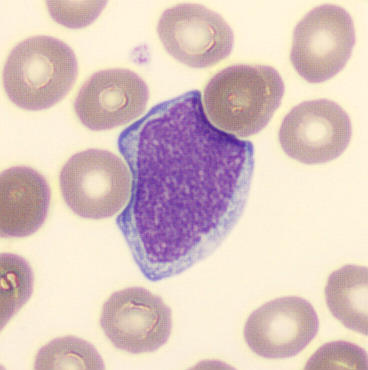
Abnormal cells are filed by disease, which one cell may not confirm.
Peripheral blood smear.
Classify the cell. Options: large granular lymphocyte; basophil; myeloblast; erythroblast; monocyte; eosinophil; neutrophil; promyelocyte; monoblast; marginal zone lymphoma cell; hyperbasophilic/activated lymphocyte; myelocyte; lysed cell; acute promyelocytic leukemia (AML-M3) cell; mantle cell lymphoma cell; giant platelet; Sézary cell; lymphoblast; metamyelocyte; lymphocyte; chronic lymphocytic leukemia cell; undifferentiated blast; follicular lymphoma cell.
Myeloblast.